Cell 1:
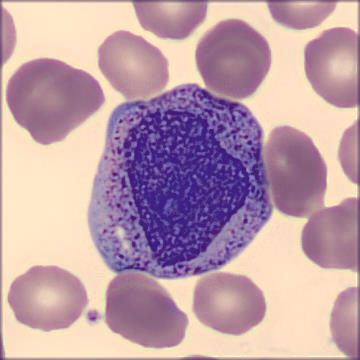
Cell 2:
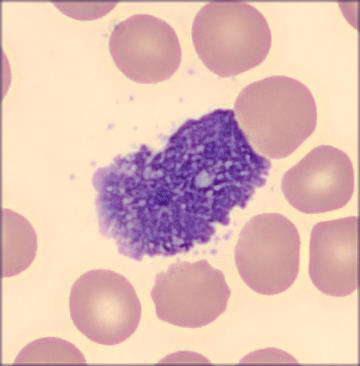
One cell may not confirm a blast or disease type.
Stained blood films; one typed cell per picture, not always from one patient.
Cell 1: acute promyelocytic leukemia (AML-M3) cell
Cell 2: lysed cell